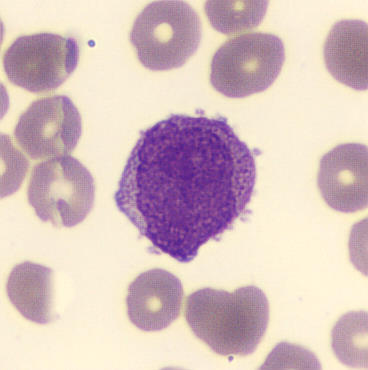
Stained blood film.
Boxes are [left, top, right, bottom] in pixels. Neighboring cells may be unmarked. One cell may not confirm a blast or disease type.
Acute promyelocytic leukemia (AML-M3) cell: [114, 109, 258, 264]